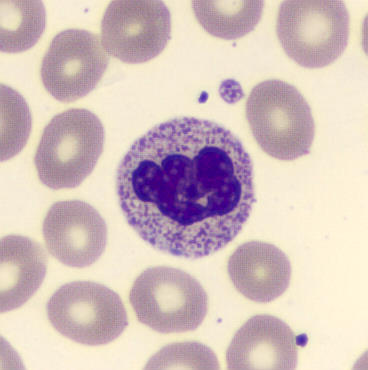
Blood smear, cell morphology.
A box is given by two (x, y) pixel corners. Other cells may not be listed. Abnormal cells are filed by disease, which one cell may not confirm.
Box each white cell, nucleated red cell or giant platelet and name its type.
Neutrophil: (113, 116)-(259, 262)